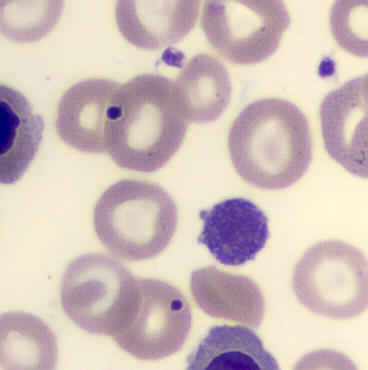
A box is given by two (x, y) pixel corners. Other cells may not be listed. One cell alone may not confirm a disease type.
Stained blood film.
(195, 196)-(272, 266): giant platelet